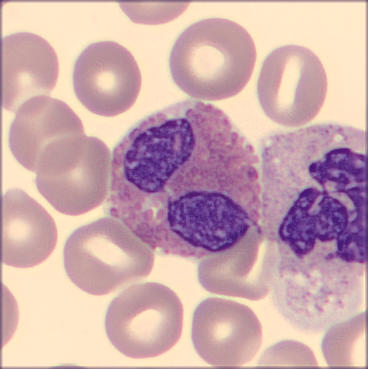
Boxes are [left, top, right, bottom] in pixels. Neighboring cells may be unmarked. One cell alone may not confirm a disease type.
Microscope photo of a blood film.
Eosinophil: [107, 98, 261, 261]
Neutrophil: [265, 68, 368, 329]